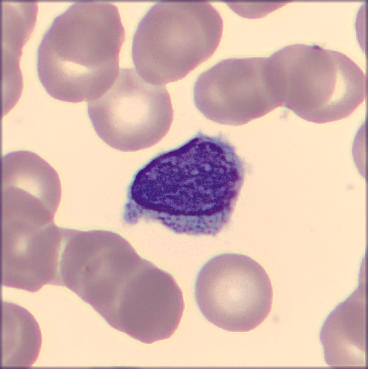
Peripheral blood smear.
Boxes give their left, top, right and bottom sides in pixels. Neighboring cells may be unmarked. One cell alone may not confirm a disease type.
Lymphocyte: left=123, top=132, right=246, bottom=238